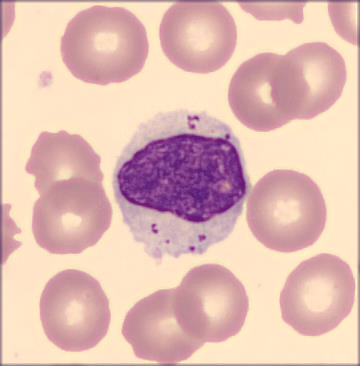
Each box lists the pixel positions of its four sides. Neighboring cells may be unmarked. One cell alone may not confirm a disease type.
Blood smear, cell morphology.
left=110, top=108, right=250, bottom=261: large granular lymphocyte